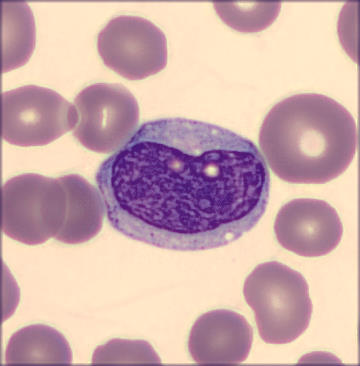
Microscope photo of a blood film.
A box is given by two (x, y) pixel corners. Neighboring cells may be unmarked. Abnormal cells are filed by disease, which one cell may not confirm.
Monocyte: (93, 114)-(272, 255)